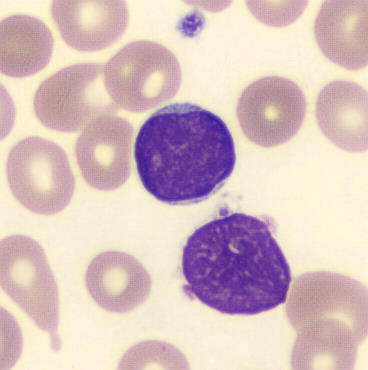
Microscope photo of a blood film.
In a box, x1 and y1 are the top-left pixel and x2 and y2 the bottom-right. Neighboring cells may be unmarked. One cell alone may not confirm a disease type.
Lymphocyte: x1=132 y1=100 x2=237 y2=205